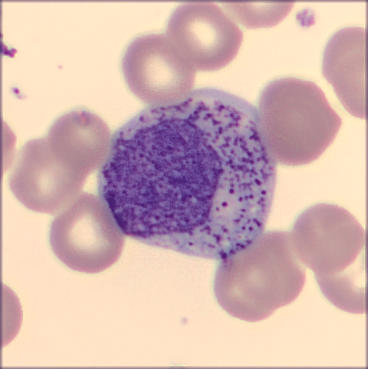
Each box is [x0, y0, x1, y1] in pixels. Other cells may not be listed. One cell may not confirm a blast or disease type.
Blood smear, cell morphology.
Promyelocyte: [95, 87, 278, 260]